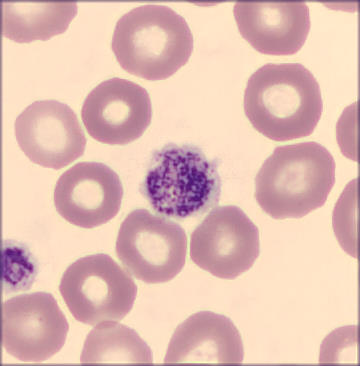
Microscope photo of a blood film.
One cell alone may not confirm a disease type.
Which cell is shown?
Giant platelet.